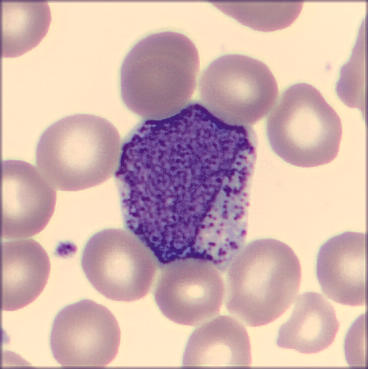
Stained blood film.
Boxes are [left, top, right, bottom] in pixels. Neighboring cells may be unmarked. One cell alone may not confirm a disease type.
Myelocyte: [113, 102, 257, 274]